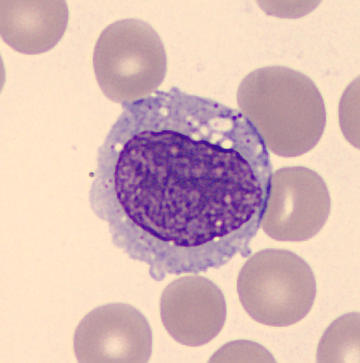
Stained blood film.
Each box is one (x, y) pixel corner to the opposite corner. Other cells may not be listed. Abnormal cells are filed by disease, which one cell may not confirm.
Monoblast: (88, 85) to (267, 282)